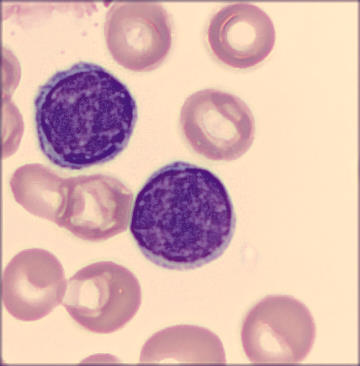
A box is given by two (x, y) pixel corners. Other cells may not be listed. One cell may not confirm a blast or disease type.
Microscope photo of a blood film.
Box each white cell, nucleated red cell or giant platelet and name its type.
Chronic lymphocytic leukemia cell: (30, 60)-(138, 171)
Chronic lymphocytic leukemia cell: (128, 158)-(236, 272)